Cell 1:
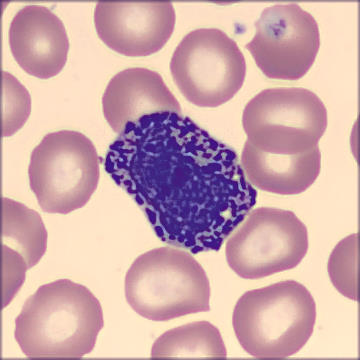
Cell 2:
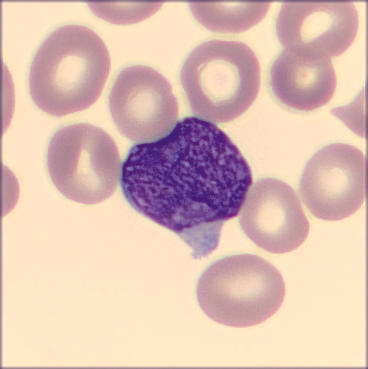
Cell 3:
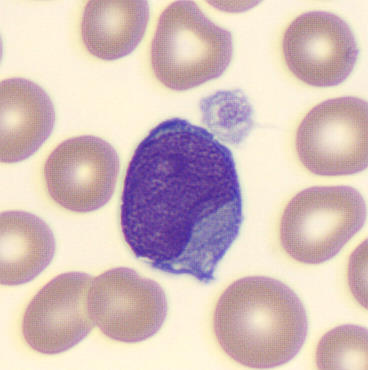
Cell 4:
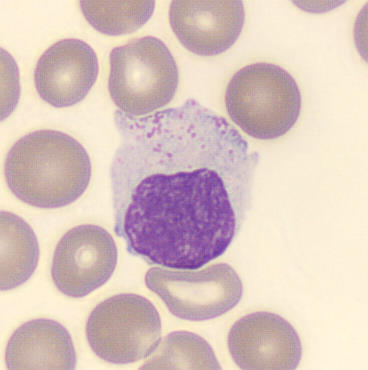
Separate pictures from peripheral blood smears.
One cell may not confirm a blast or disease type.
Cell 1: basophil
Cell 2: lymphoblast
Cell 3: myeloblast
Cell 4: large granular lymphocyte